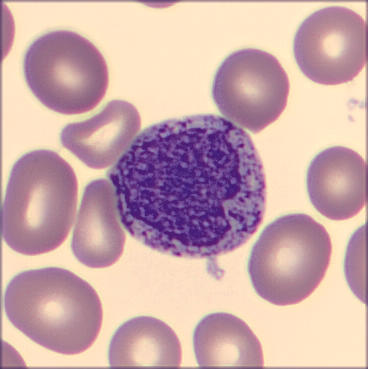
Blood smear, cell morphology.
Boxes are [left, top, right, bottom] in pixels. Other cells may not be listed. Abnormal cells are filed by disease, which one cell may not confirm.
Myelocyte: [107, 112, 268, 261]